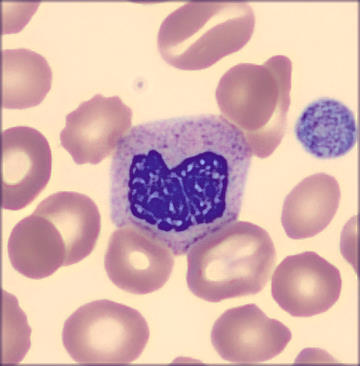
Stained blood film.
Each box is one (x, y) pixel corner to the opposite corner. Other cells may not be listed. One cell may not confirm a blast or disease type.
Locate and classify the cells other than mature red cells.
Neutrophil: (107, 114) to (251, 258)